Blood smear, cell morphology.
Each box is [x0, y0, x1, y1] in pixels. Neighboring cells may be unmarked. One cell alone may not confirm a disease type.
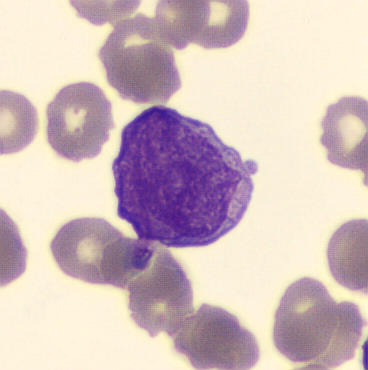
Acute promyelocytic leukemia (AML-M3) cell: [109, 103, 257, 250]